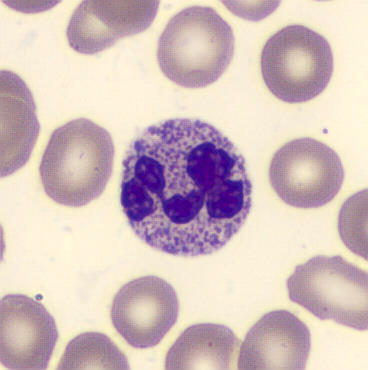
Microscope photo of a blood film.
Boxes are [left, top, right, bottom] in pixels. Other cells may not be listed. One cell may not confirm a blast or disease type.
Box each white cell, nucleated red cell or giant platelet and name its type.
Neutrophil: [114, 114, 258, 261]